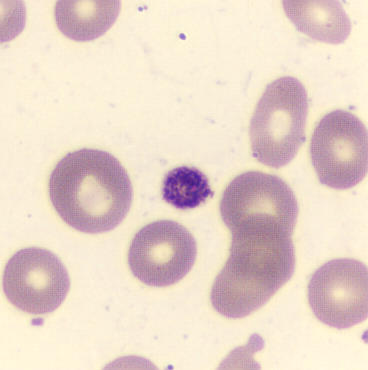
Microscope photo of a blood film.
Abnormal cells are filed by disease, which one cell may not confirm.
Cell type: giant platelet.